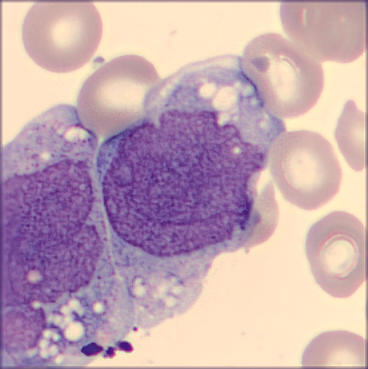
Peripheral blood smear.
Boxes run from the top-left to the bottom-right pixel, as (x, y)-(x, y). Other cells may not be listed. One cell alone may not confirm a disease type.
(1, 100)-(112, 369): monoblast
(96, 53)-(289, 334): monoblast